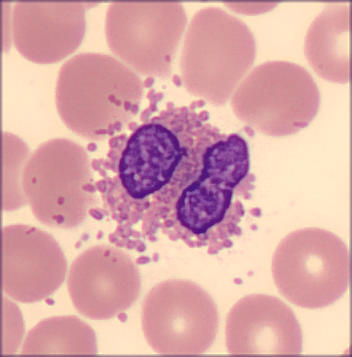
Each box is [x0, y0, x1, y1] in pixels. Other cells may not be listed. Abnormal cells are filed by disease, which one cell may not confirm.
Stained blood film.
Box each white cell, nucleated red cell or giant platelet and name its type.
Eosinophil: [91, 102, 254, 262]